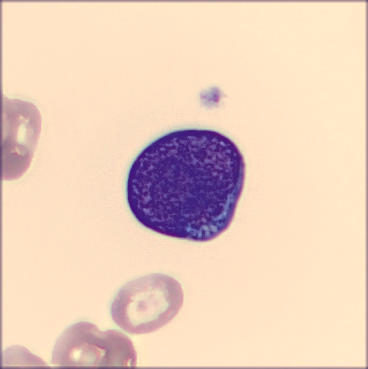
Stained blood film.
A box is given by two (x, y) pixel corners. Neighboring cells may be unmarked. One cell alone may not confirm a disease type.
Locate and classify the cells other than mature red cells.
Lymphoblast: (124, 124)-(247, 244)